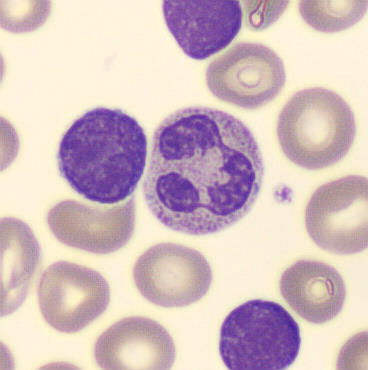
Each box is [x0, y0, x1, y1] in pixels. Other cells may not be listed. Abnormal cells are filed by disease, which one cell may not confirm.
Stained blood film.
Follicular lymphoma cell: [55, 104, 148, 203]